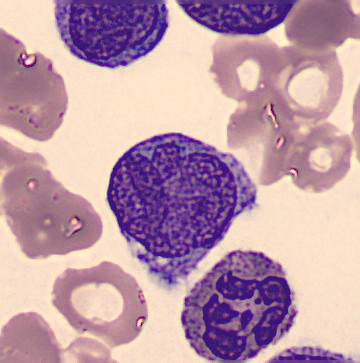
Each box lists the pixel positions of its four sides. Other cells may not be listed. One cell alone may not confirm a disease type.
Microscope photo of a blood film.
Monoblast: left=103, top=130, right=256, bottom=290